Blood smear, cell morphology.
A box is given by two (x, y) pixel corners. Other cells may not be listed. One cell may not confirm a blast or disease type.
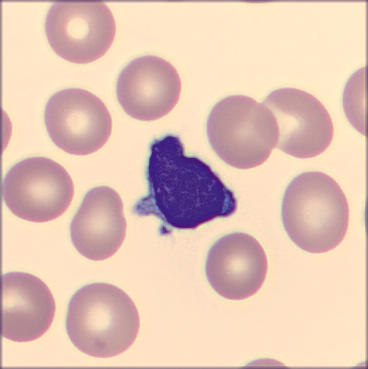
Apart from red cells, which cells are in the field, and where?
Lymphocyte: (137, 133)-(235, 231)